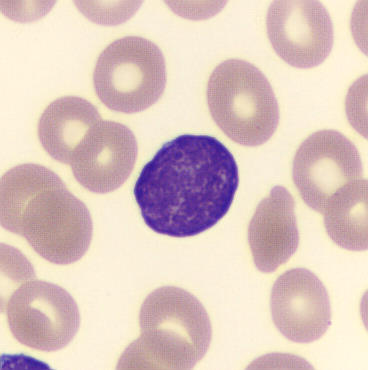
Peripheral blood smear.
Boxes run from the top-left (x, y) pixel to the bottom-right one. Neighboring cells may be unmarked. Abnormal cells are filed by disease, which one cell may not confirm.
Mantle cell lymphoma cell: (133, 131) to (241, 240)